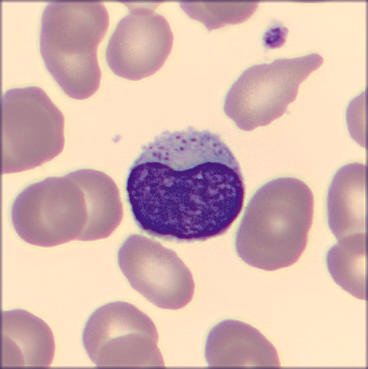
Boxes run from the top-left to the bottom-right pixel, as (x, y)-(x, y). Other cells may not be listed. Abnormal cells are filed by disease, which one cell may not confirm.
Microscope photo of a blood film.
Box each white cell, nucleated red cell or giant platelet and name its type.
Large granular lymphocyte: (124, 126)-(246, 242)